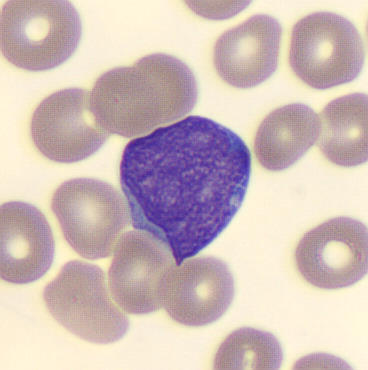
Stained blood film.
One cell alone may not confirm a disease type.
Cell type: myeloblast.